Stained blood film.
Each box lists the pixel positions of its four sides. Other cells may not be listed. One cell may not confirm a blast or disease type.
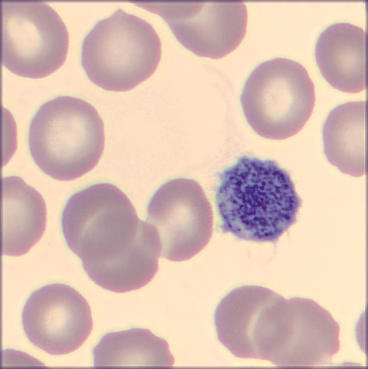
Giant platelet: left=212, top=154, right=302, bottom=244